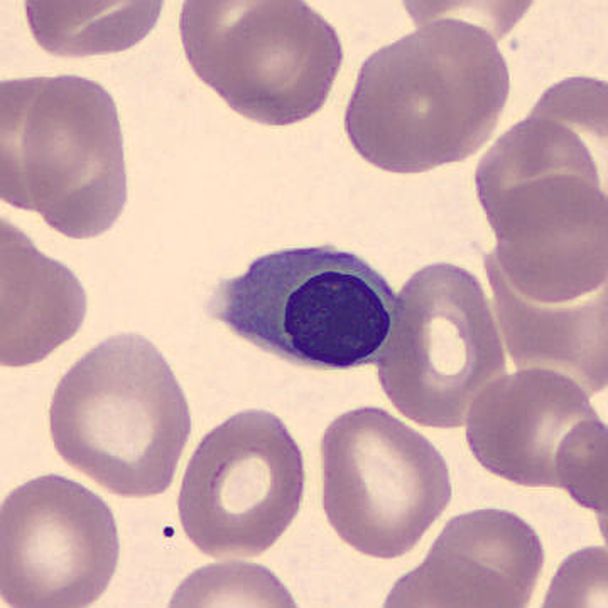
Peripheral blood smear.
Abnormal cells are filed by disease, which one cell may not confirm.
Erythroblast.